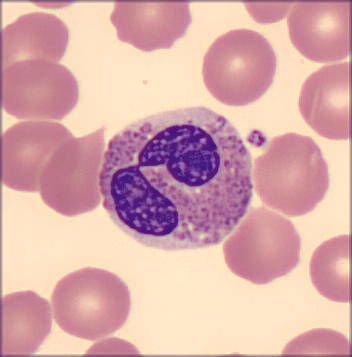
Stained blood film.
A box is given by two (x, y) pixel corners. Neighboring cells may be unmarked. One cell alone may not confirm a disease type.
Eosinophil: (100, 103)-(253, 251)